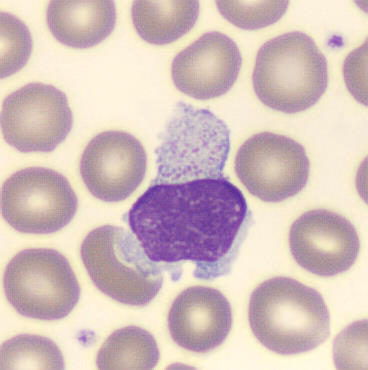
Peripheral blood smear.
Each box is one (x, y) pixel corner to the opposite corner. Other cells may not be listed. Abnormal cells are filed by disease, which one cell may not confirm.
Large granular lymphocyte: (125, 171) to (252, 278)